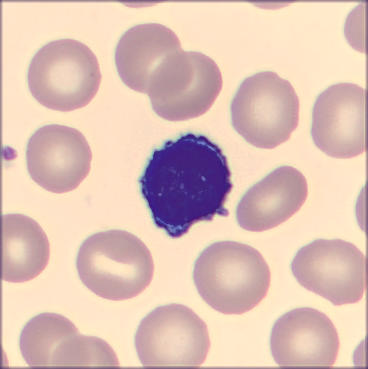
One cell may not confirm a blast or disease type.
Peripheral blood smear.
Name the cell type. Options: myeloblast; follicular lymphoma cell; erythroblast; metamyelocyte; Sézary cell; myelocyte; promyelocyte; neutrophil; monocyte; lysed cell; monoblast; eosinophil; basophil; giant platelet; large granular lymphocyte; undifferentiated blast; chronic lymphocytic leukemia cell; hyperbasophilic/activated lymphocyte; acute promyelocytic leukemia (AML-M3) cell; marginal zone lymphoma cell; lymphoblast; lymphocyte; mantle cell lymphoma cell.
This is a chronic lymphocytic leukemia cell.